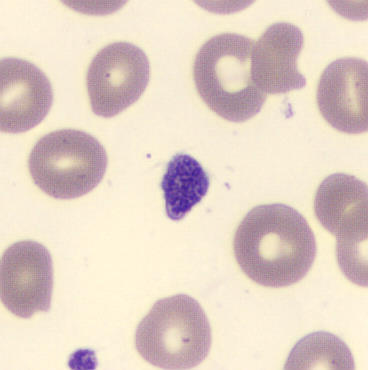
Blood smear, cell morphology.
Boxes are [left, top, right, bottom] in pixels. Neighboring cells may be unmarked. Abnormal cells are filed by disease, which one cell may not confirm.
Giant platelet: [160, 153, 212, 221]